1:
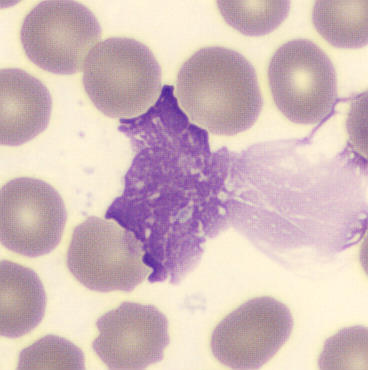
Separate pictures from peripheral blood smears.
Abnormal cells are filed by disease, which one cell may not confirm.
Lysed cell.
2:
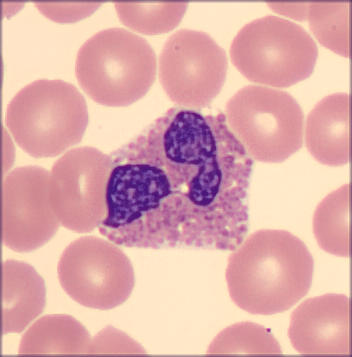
Eosinophil.
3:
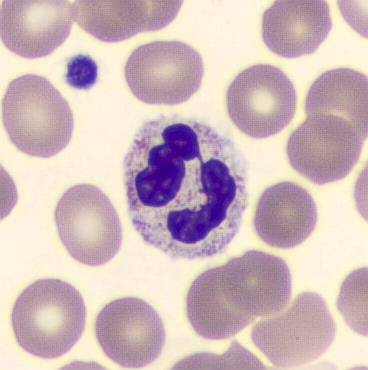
Neutrophil.